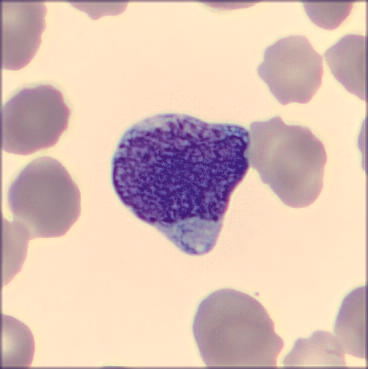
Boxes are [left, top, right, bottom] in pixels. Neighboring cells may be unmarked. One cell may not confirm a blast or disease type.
Peripheral blood smear.
[108, 108, 249, 256]: lymphoblast